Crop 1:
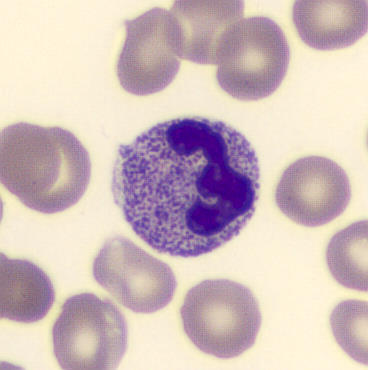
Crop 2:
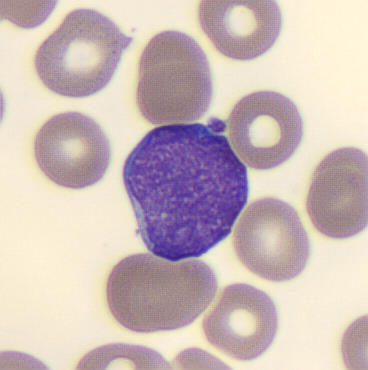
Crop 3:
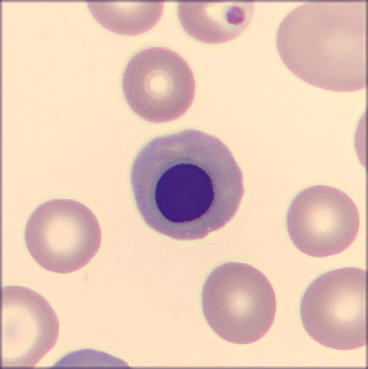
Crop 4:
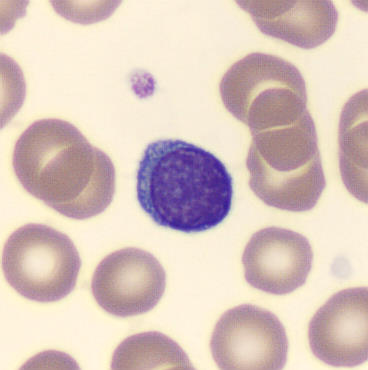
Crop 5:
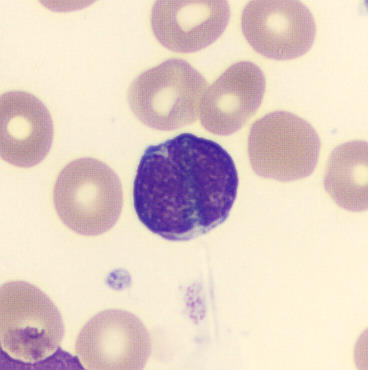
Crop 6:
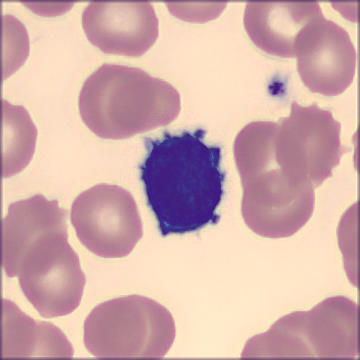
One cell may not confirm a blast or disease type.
Separate pictures from peripheral blood smears.
Crop 1: neutrophil
Crop 2: undifferentiated blast
Crop 3: erythroblast
Crop 4: hyperbasophilic/activated lymphocyte
Crop 5: mantle cell lymphoma cell
Crop 6: chronic lymphocytic leukemia cell